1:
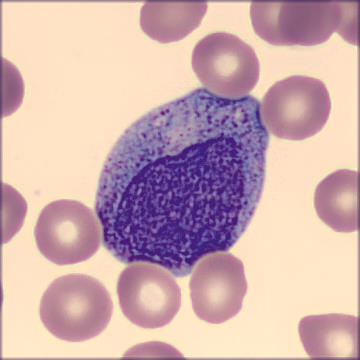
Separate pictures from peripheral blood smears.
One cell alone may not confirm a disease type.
Promyelocyte.
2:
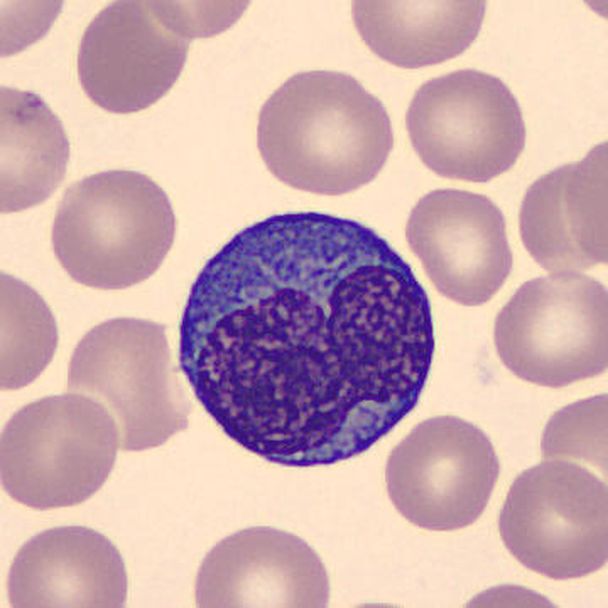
Large granular lymphocyte.
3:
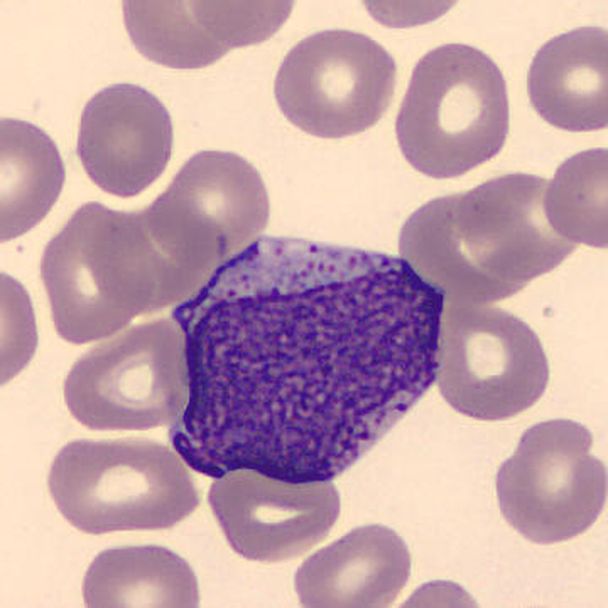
Myelocyte.